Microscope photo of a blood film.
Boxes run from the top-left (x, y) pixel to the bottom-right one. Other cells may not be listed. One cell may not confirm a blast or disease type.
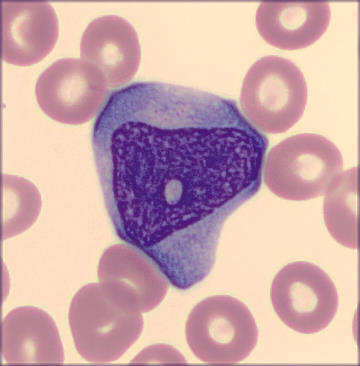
Large granular lymphocyte: (90, 79) to (264, 292)